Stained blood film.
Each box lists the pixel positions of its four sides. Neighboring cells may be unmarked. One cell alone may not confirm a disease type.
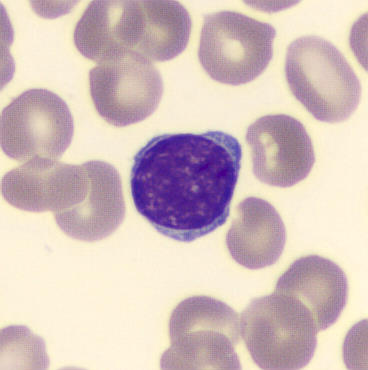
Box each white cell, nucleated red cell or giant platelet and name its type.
Marginal zone lymphoma cell: left=128, top=127, right=244, bottom=243